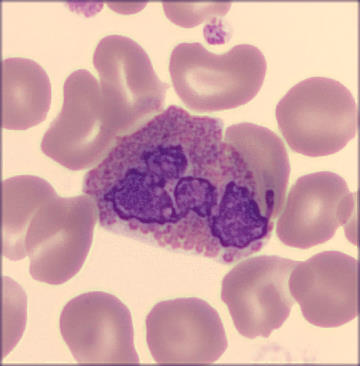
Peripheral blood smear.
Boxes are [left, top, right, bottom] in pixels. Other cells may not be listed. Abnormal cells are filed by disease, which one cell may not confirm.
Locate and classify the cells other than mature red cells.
Eosinophil: [54, 1, 108, 16]
Eosinophil: [82, 105, 271, 262]